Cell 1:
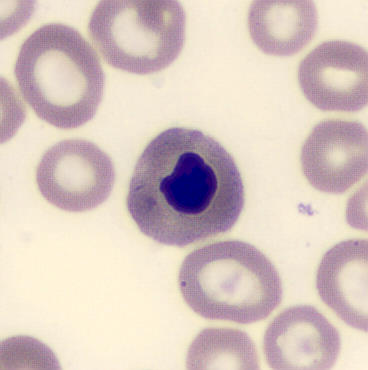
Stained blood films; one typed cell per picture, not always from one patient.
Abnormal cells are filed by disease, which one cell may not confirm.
Erythroblast.
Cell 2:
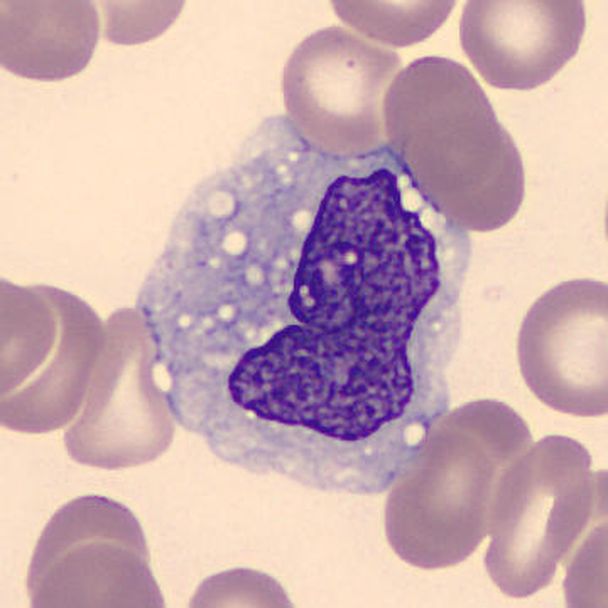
Monocyte.
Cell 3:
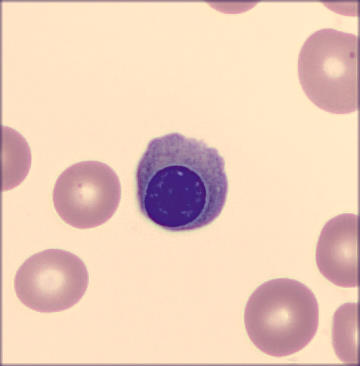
Erythroblast.
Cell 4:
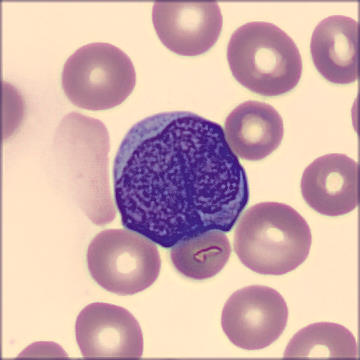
Acute promyelocytic leukemia (AML-M3) cell.
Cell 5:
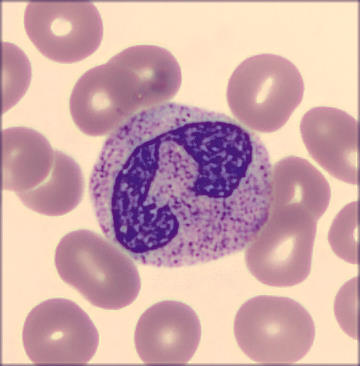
Neutrophil.
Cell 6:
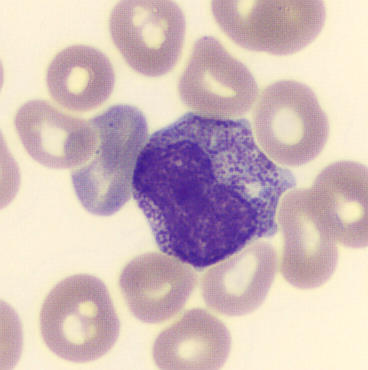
Metamyelocyte.